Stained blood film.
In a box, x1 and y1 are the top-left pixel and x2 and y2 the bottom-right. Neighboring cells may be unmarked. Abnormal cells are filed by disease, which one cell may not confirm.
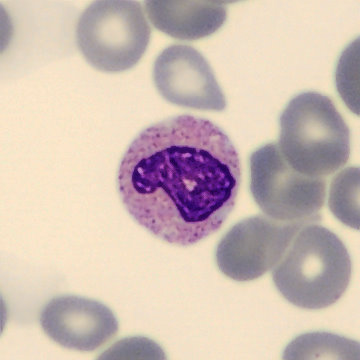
Neutrophil: x1=115 y1=114 x2=243 y2=248